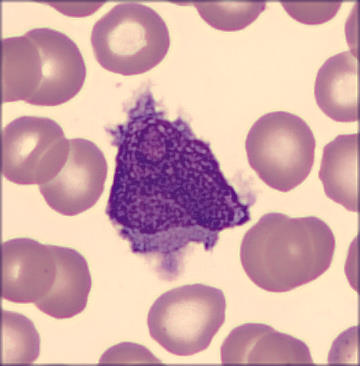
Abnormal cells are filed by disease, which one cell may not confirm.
Microscope photo of a blood film.
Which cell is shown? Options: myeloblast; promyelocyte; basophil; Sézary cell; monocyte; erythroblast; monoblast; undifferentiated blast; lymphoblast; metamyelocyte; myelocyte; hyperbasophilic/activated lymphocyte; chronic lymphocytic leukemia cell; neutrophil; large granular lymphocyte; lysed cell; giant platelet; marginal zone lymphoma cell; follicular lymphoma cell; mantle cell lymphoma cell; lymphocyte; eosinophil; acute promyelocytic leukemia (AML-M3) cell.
Mantle cell lymphoma cell.